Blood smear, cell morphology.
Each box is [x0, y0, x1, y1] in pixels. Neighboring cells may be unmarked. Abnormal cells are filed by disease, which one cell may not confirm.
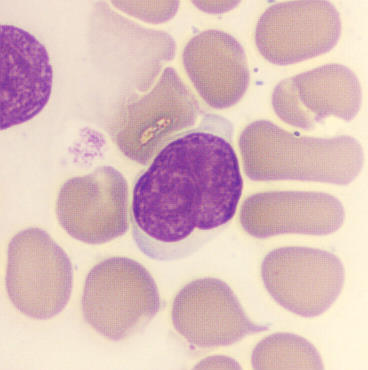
[127, 125, 245, 262]: Sézary cell